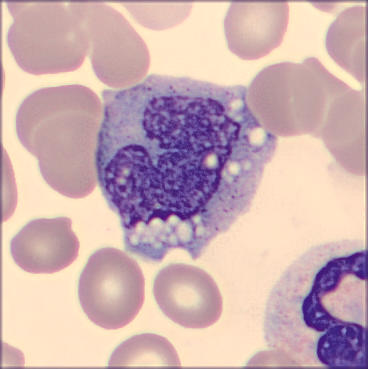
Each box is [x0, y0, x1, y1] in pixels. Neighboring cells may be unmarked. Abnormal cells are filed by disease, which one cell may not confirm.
Stained blood film.
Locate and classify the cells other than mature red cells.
Monocyte: [93, 71, 272, 263]
Neutrophil: [264, 236, 366, 368]